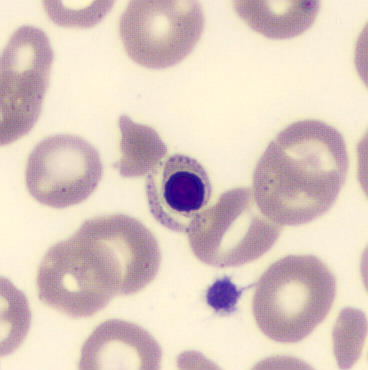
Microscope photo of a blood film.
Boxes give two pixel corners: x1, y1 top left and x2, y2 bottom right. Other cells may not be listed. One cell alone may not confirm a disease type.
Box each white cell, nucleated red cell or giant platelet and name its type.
Erythroblast: x1=145 y1=155 x2=212 y2=233